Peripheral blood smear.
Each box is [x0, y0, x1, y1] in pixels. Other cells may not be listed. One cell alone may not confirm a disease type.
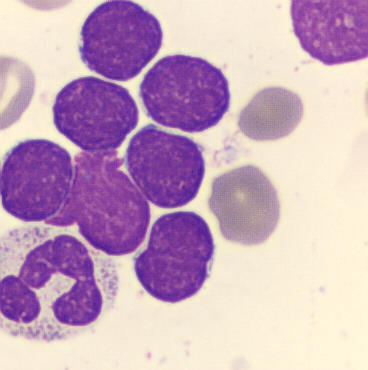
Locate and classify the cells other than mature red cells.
Follicular lymphoma cell: [0, 115, 67, 222]
Neutrophil: [1, 219, 110, 337]
Follicular lymphoma cell: [47, 68, 137, 148]
Follicular lymphoma cell: [66, 0, 156, 56]
Follicular lymphoma cell: [71, 152, 124, 248]
Follicular lymphoma cell: [120, 124, 203, 190]
Follicular lymphoma cell: [131, 199, 242, 314]
Follicular lymphoma cell: [138, 52, 233, 132]
8 cells are marked: follicular lymphoma cell (7) and neutrophil (1).